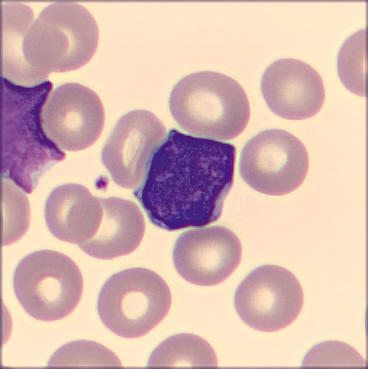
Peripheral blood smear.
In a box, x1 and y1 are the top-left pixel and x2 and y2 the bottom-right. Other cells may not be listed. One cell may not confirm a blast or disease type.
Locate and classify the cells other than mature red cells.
Lysed cell: x1=0 y1=60 x2=56 y2=169
Chronic lymphocytic leukemia cell: x1=136 y1=127 x2=236 y2=232